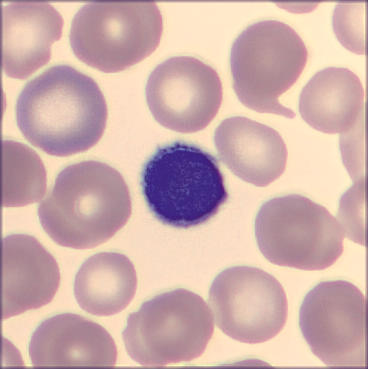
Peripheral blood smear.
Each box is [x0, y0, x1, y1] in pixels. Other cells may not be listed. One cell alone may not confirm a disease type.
[137, 138, 227, 228]: lymphocyte